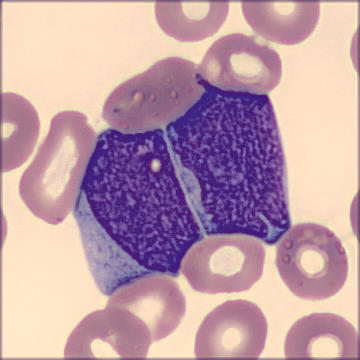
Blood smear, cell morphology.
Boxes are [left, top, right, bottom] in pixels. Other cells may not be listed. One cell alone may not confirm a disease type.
Undifferentiated blast: [72, 121, 200, 296]
Undifferentiated blast: [166, 83, 291, 247]